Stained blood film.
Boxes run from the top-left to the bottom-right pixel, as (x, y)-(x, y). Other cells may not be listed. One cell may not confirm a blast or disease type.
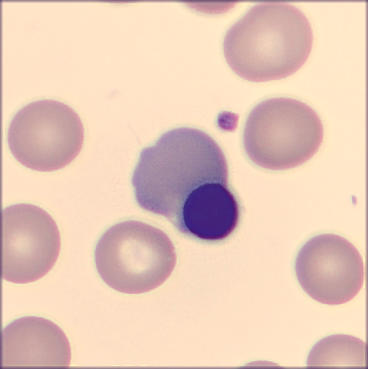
Erythroblast: (131, 124)-(237, 240)